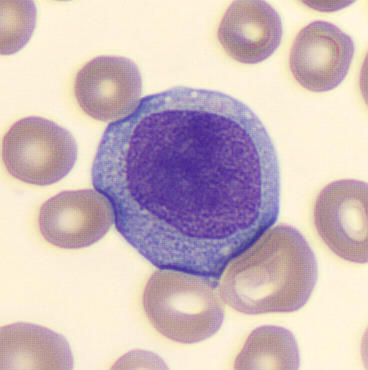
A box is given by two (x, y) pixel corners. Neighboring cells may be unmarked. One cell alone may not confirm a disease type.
Stained blood film.
Monoblast: (88, 78)-(287, 283)